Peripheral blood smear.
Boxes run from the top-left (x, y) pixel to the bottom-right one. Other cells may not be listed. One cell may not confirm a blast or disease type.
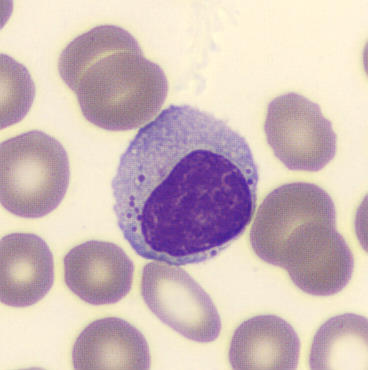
Large granular lymphocyte: (110, 104) to (261, 268)